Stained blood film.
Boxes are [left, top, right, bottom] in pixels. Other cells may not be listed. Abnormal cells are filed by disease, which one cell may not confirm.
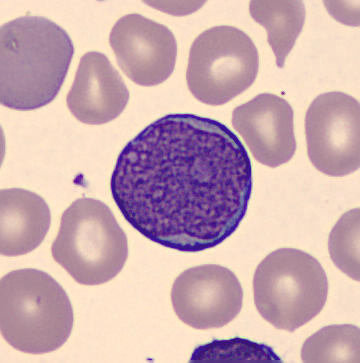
Lymphoblast: [109, 111, 254, 255]